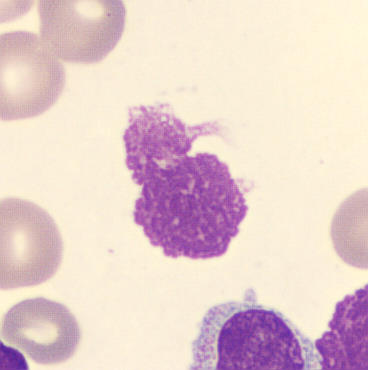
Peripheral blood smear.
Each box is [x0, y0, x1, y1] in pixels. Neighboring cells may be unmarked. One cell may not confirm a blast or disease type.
[122, 115, 251, 262]: lysed cell